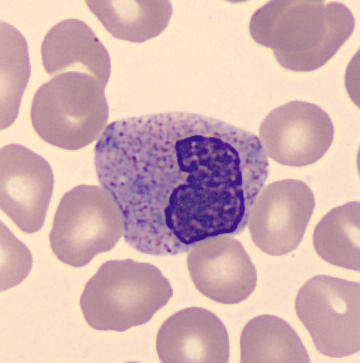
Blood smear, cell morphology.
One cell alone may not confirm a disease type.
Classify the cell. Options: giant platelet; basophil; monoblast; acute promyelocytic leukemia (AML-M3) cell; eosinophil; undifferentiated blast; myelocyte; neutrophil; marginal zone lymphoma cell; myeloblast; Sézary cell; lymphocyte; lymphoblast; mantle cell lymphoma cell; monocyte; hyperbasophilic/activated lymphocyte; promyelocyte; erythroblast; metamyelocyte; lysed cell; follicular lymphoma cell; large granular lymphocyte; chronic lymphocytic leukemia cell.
Metamyelocyte.